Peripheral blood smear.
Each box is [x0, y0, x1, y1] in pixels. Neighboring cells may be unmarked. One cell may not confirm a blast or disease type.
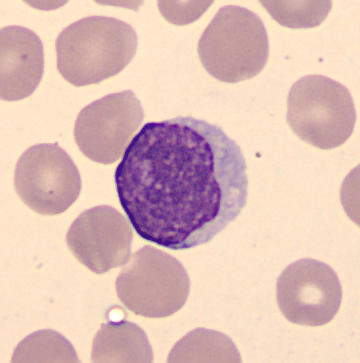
[113, 114, 250, 253]: lymphocyte